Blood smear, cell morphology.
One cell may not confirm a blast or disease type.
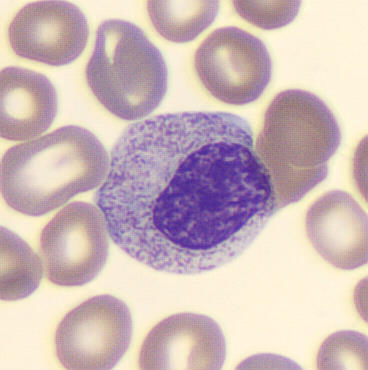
Myelocyte.